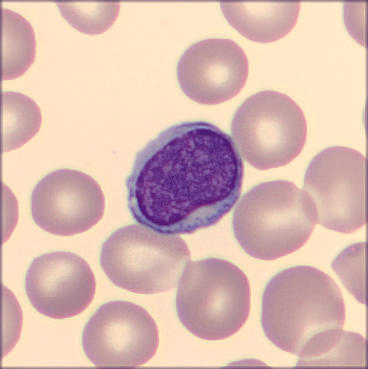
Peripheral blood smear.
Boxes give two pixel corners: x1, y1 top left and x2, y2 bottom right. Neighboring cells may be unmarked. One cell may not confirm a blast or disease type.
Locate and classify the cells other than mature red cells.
Lymphocyte: x1=125 y1=118 x2=244 y2=235